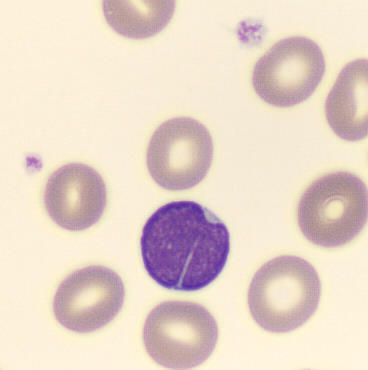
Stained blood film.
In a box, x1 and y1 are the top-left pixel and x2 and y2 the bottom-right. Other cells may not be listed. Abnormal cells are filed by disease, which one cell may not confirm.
Follicular lymphoma cell: x1=137 y1=196 x2=232 y2=295